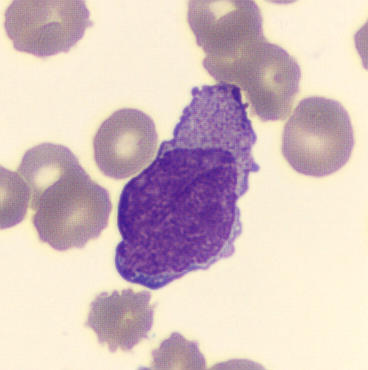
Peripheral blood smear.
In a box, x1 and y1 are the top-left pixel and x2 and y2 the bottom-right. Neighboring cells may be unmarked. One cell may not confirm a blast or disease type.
Acute promyelocytic leukemia (AML-M3) cell: x1=113 y1=84 x2=258 y2=293